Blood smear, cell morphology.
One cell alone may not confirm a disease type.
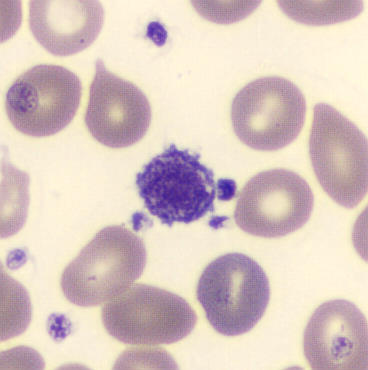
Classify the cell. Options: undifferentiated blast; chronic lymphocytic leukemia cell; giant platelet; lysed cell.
This is a giant platelet.